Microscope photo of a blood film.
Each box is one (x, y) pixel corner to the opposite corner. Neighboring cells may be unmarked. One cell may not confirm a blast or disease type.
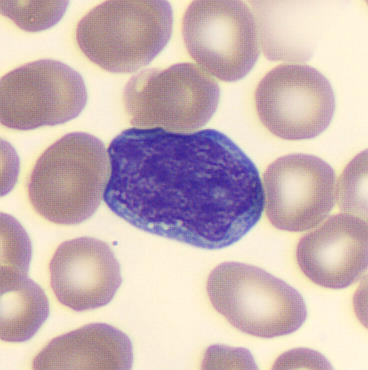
(98, 117) to (265, 253): mantle cell lymphoma cell